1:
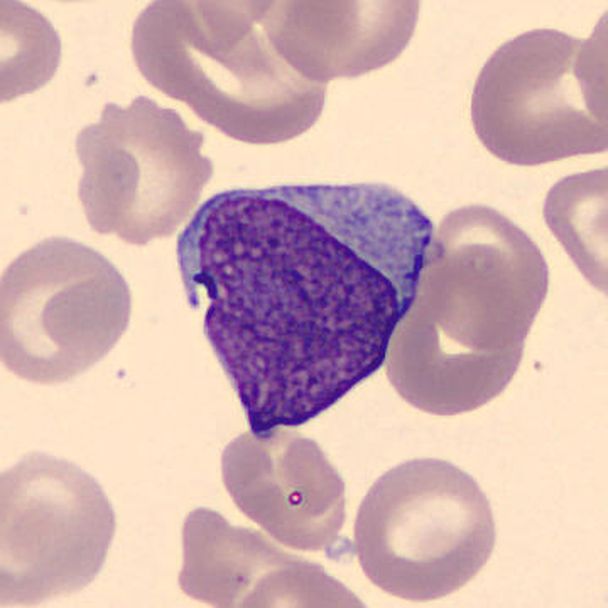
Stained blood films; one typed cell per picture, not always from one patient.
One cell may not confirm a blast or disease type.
Myeloblast.
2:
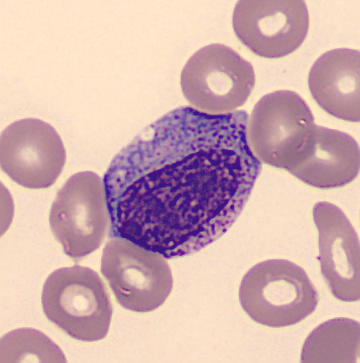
Myelocyte.
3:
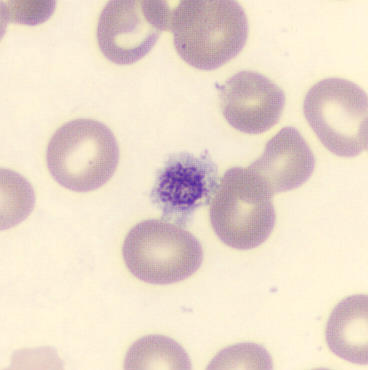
Giant platelet.